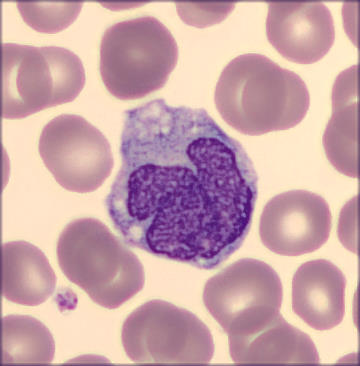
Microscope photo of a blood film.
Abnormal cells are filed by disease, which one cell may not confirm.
The cell is a monocyte.